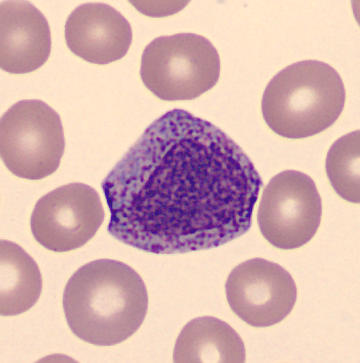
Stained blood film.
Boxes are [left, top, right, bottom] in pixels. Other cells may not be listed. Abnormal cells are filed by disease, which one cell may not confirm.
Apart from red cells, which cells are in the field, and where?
Promyelocyte: [101, 105, 262, 255]